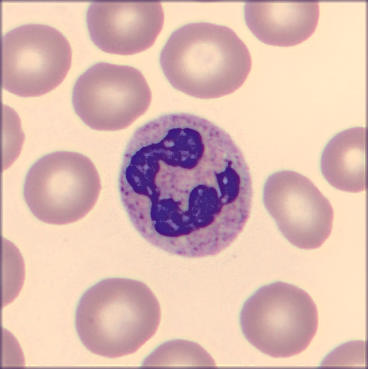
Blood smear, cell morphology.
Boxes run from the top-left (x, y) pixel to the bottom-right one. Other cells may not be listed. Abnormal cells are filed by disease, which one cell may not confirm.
Neutrophil: (116, 111) to (254, 260)